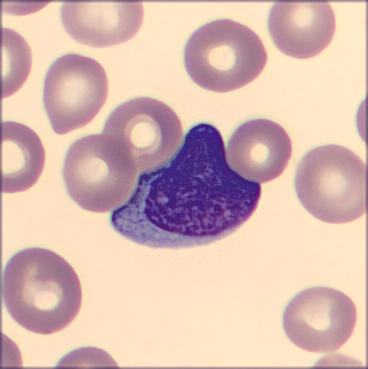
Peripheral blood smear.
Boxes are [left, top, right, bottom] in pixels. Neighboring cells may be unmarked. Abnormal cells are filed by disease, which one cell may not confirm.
Myeloblast: [109, 121, 261, 251]